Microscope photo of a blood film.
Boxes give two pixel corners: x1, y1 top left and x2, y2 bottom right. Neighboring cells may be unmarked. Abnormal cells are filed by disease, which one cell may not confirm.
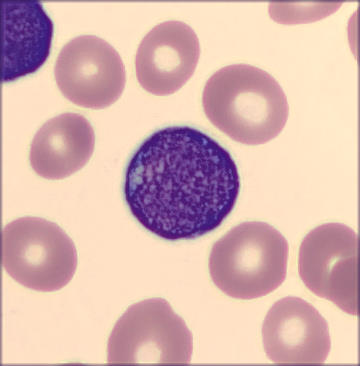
Lymphoblast: x1=121 y1=123 x2=241 y2=241